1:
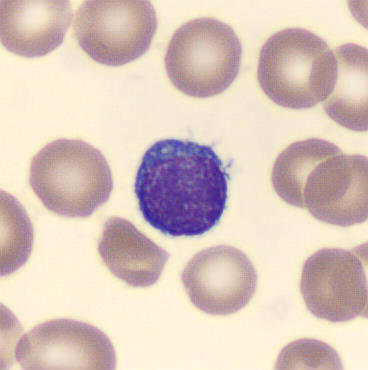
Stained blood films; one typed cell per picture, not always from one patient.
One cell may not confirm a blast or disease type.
Hyperbasophilic/activated lymphocyte.
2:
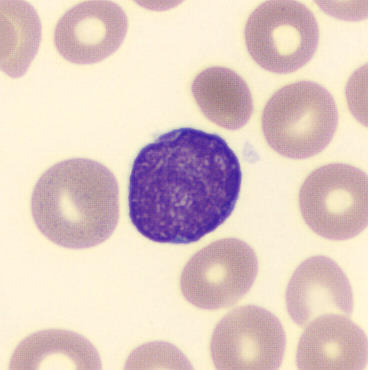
Mantle cell lymphoma cell.
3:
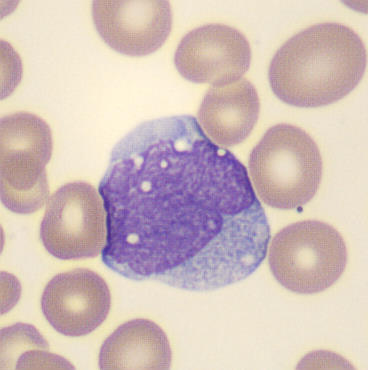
Monocyte.
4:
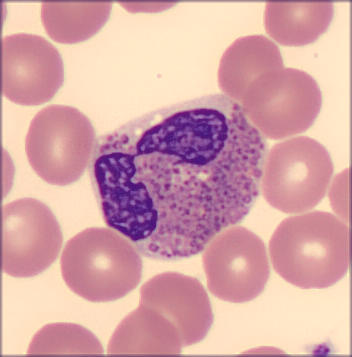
Eosinophil.
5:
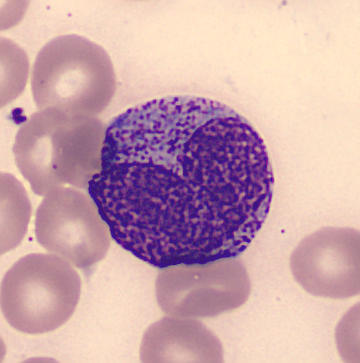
Promyelocyte.
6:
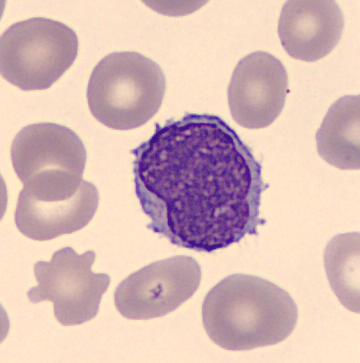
Mantle cell lymphoma cell.